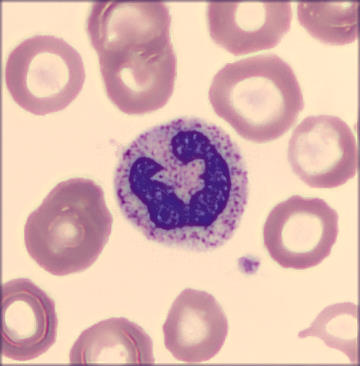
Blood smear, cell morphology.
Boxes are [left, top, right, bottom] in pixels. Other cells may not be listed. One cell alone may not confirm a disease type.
[112, 115, 251, 254]: neutrophil